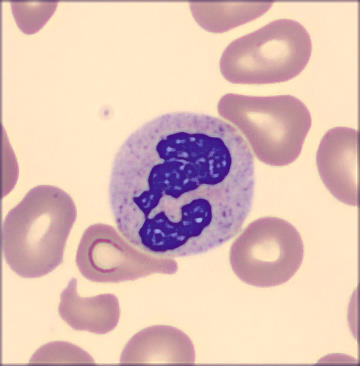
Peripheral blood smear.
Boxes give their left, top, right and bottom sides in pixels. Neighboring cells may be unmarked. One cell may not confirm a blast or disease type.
Neutrophil: left=106, top=109, right=256, bottom=260